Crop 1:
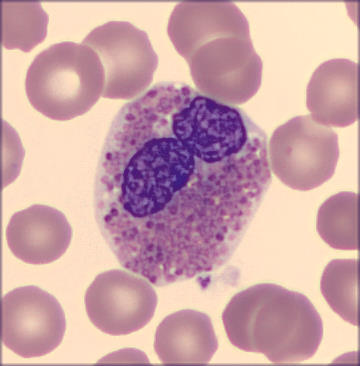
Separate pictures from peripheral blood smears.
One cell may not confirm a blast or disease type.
Eosinophil.
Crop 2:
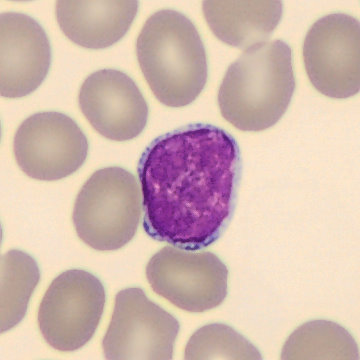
Chronic lymphocytic leukemia cell.